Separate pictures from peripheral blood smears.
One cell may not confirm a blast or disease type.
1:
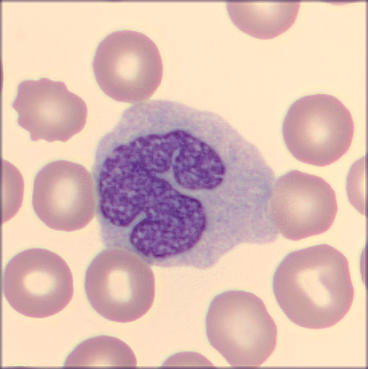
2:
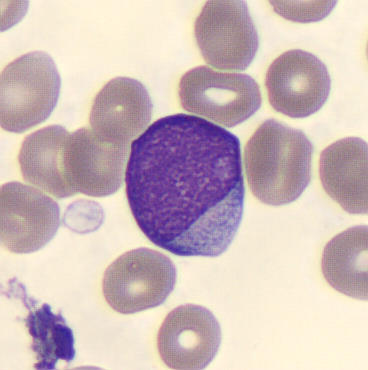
1: monocyte
2: myeloblast